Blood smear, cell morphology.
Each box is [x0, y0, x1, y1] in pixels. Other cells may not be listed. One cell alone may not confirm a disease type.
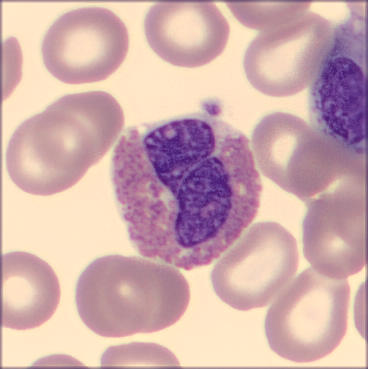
[109, 115, 260, 270]: eosinophil